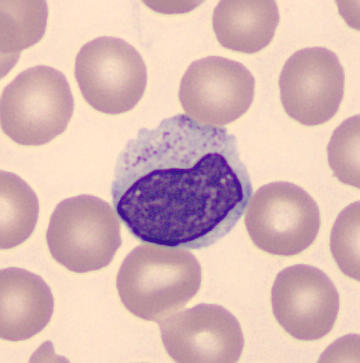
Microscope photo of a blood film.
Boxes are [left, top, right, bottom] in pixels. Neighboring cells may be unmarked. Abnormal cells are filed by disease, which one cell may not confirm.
[109, 114, 253, 253]: chronic lymphocytic leukemia cell